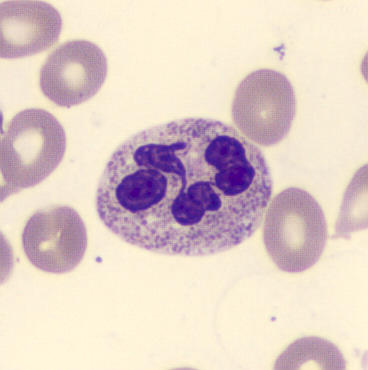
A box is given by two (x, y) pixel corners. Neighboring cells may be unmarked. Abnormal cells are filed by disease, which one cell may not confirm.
Blood smear, cell morphology.
Neutrophil: (92, 113)-(276, 261)